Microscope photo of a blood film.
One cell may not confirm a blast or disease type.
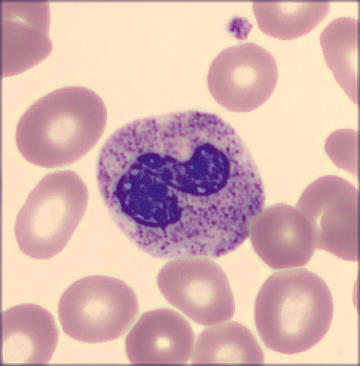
Cell type: neutrophil.